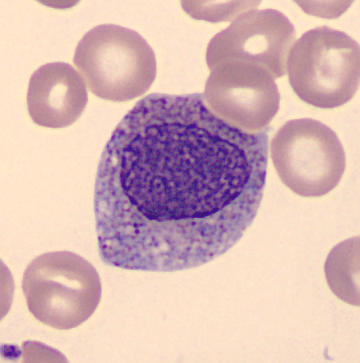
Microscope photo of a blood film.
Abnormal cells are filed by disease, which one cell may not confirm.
Promyelocyte.